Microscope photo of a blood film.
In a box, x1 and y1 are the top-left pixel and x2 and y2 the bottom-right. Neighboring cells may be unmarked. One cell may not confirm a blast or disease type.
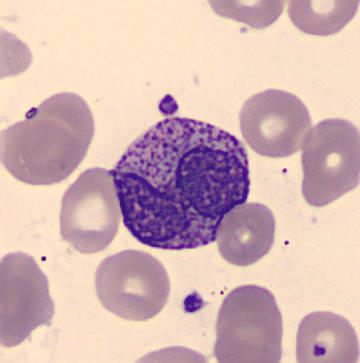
Metamyelocyte: x1=109 y1=115 x2=251 y2=253